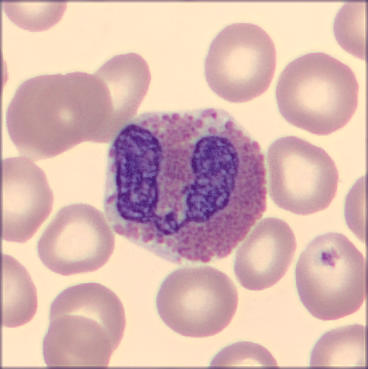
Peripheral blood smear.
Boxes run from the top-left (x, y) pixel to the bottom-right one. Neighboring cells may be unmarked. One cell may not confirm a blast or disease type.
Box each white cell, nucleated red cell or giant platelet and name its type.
Eosinophil: (102, 107) to (268, 263)